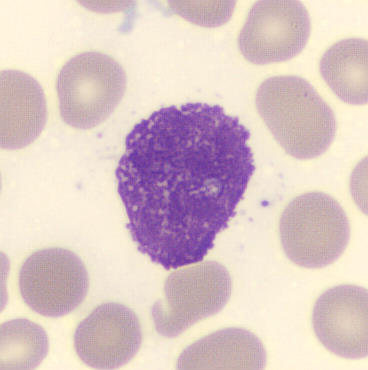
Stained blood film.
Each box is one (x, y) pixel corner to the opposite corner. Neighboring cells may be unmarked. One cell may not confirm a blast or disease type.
Lysed cell: (113, 100) to (256, 270)